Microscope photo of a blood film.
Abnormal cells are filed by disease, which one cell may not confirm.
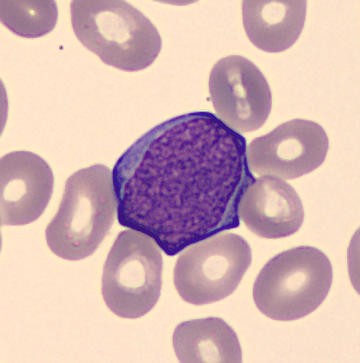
The cell is a myeloblast.